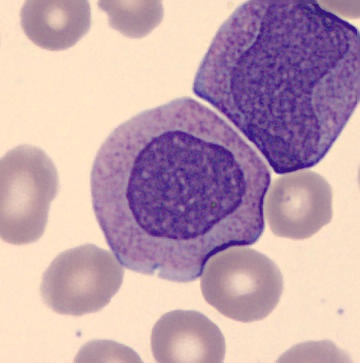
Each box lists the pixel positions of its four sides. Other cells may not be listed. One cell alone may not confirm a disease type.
Microscope photo of a blood film.
left=89, top=96, right=271, bottom=284: acute promyelocytic leukemia (AML-M3) cell
left=191, top=0, right=358, bottom=173: acute promyelocytic leukemia (AML-M3) cell